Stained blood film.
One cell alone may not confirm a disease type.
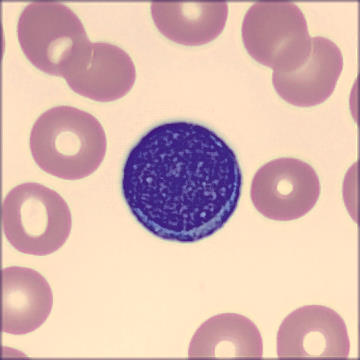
The cell is an undifferentiated blast.